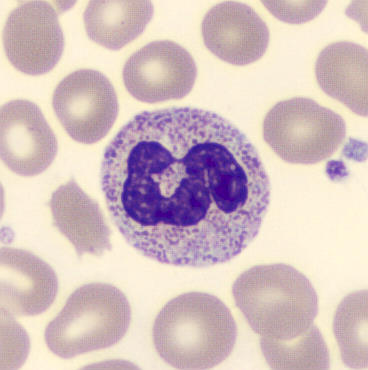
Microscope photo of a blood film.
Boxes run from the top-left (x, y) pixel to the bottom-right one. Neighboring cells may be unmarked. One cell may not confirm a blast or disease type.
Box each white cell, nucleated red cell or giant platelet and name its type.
Neutrophil: (96, 103) to (273, 271)